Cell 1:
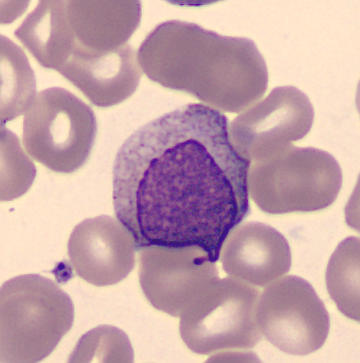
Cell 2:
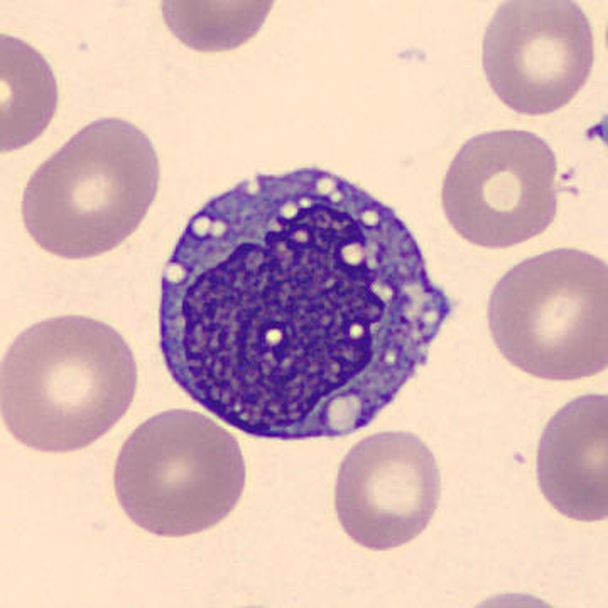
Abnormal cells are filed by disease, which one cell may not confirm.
Cells from blood smears; they may come from different patients.
Cell 1: myelocyte
Cell 2: monoblast